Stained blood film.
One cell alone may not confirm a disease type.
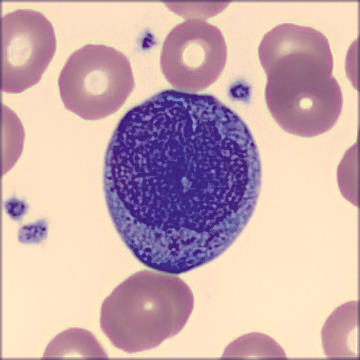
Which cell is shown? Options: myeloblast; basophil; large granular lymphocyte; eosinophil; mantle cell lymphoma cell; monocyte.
This is a myeloblast.